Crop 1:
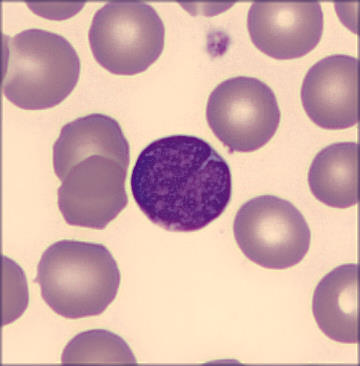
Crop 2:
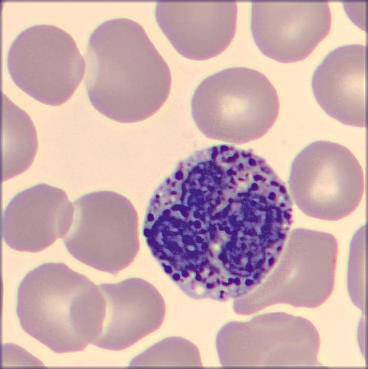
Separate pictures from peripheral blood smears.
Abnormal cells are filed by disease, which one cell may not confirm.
Crop 1: follicular lymphoma cell
Crop 2: basophil